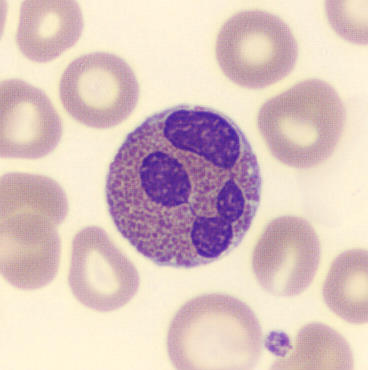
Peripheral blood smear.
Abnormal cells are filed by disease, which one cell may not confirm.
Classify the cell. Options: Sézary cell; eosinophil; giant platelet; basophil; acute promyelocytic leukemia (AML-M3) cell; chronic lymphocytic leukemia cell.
The cell is an eosinophil.